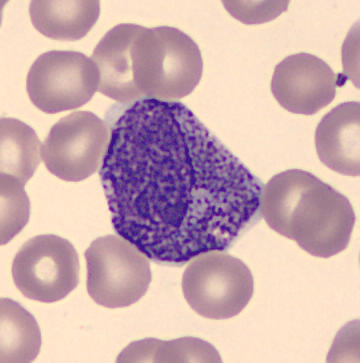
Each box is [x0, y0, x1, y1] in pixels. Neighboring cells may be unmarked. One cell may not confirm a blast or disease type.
Microscope photo of a blood film.
[96, 94, 261, 267]: promyelocyte